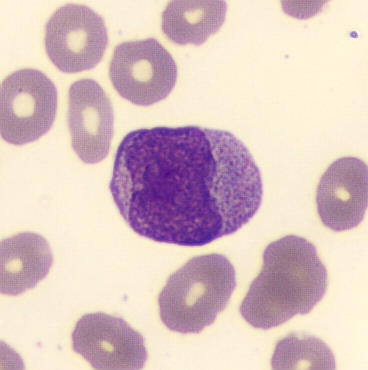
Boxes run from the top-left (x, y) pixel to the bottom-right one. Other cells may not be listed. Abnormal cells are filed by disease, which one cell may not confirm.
Peripheral blood smear.
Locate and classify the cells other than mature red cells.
Acute promyelocytic leukemia (AML-M3) cell: (107, 122) to (266, 249)